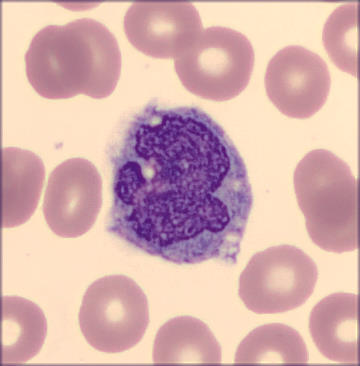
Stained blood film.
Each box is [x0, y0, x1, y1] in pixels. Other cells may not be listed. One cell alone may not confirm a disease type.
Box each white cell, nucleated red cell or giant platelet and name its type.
Monocyte: [101, 103, 254, 266]